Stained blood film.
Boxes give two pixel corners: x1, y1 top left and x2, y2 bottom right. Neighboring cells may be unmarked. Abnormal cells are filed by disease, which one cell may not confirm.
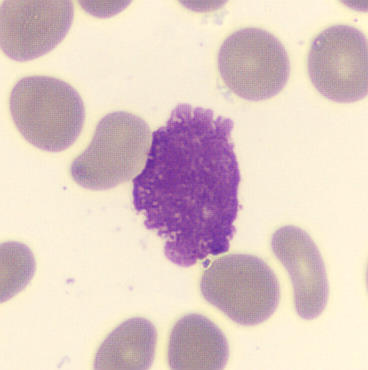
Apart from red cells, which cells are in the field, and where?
Lysed cell: x1=129 y1=102 x2=245 y2=268